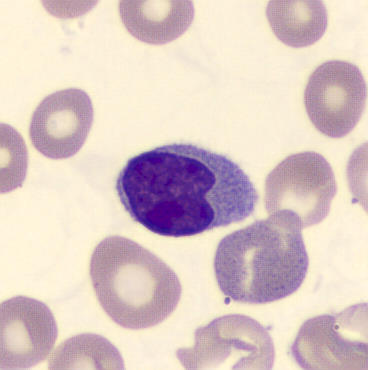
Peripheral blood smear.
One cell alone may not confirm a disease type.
The cell is a lymphocyte.